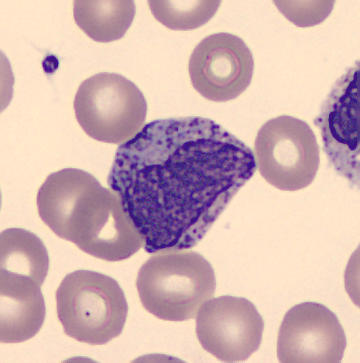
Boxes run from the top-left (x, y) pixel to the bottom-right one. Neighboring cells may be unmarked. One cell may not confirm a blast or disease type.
Stained blood film.
(106, 114) to (256, 255): myelocyte